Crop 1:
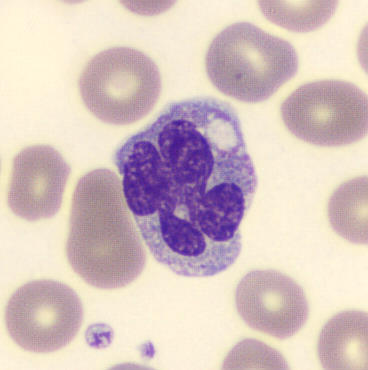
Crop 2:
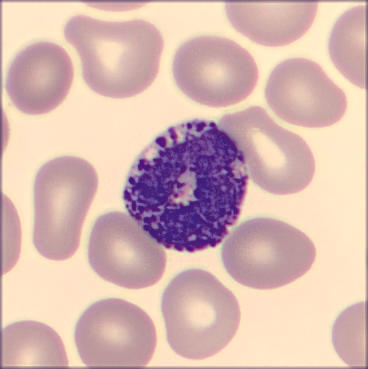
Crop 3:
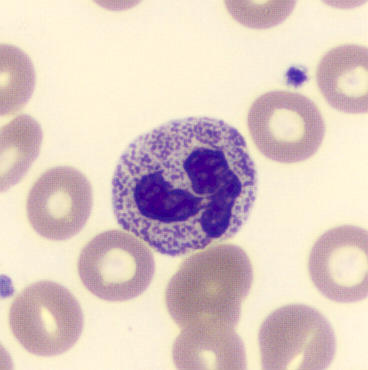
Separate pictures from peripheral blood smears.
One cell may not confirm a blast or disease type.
Crop 1: monocyte
Crop 2: basophil
Crop 3: neutrophil